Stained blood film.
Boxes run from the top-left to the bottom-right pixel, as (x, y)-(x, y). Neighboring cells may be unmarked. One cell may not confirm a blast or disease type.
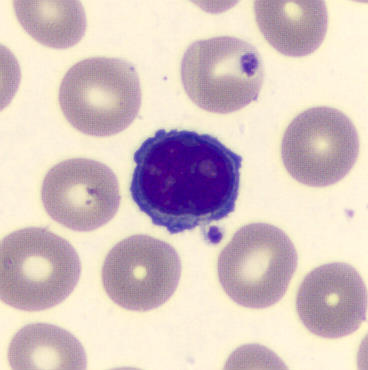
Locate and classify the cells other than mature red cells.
Lymphocyte: (129, 124)-(243, 233)